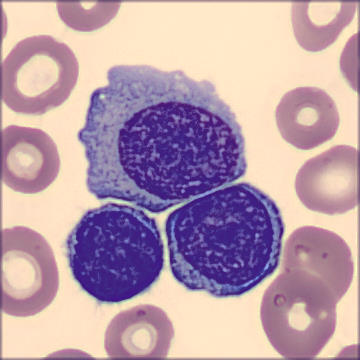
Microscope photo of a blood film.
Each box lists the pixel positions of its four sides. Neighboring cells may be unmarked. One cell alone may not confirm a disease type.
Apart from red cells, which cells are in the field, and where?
Lymphocyte: left=65, top=202, right=165, bottom=304
Hyperbasophilic/activated lymphocyte: left=77, top=63, right=248, bottom=217
Lymphocyte: left=165, top=182, right=284, bottom=298
3 cells are marked: lymphocyte (2) and hyperbasophilic/activated lymphocyte (1).